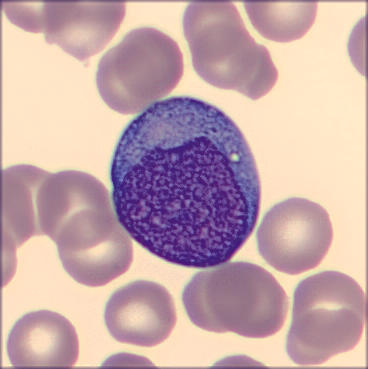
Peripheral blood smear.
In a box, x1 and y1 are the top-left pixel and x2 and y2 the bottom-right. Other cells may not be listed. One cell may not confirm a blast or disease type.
x1=106 y1=94 x2=263 y2=269: monoblast